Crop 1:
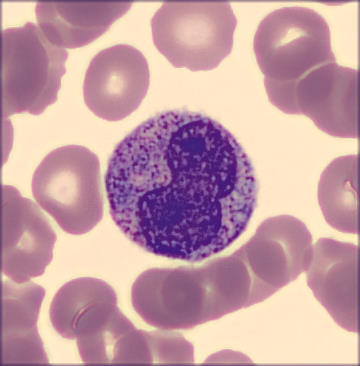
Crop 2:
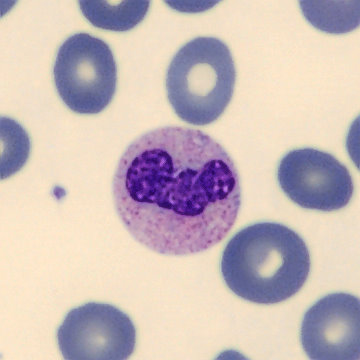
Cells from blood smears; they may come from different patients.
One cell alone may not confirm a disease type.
Crop 1: metamyelocyte
Crop 2: neutrophil